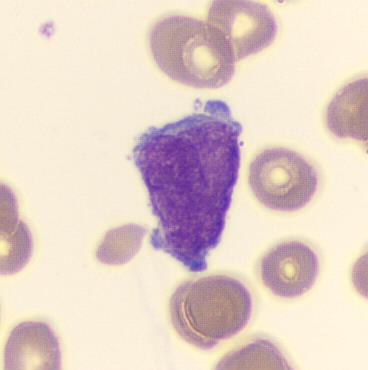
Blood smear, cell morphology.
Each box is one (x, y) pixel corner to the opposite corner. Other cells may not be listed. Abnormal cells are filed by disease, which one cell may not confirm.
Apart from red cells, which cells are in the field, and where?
Acute promyelocytic leukemia (AML-M3) cell: (129, 97) to (246, 273)